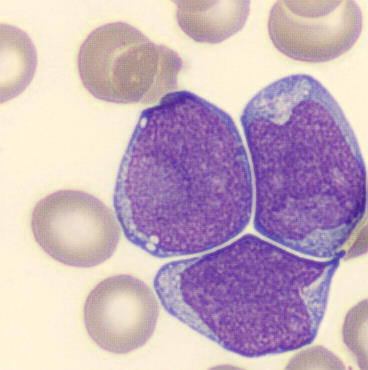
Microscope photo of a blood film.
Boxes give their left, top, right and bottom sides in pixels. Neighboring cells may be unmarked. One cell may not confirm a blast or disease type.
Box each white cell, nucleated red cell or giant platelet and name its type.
Myeloblast: left=108, top=88, right=255, bottom=260
Myeloblast: left=152, top=232, right=342, bottom=358
Myeloblast: left=237, top=69, right=368, bottom=263
3 cells are marked: myeloblast (3).